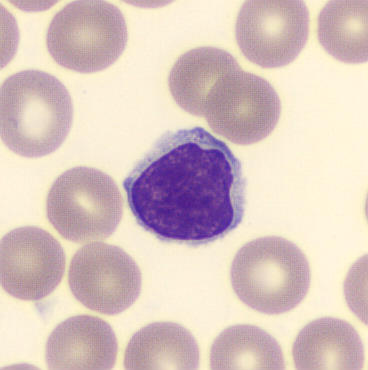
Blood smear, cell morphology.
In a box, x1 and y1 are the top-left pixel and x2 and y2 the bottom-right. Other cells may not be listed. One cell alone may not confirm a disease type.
Lymphocyte: x1=122 y1=124 x2=248 y2=246